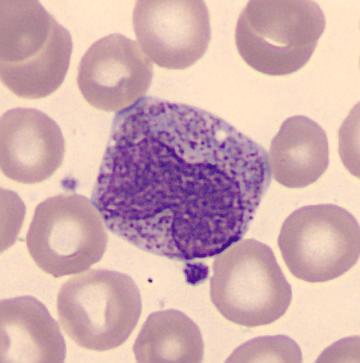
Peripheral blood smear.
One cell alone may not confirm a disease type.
This is a metamyelocyte.